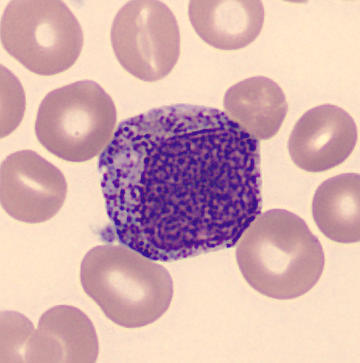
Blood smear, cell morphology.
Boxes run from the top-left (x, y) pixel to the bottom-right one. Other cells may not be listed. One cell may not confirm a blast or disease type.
(96, 102) to (263, 262): promyelocyte